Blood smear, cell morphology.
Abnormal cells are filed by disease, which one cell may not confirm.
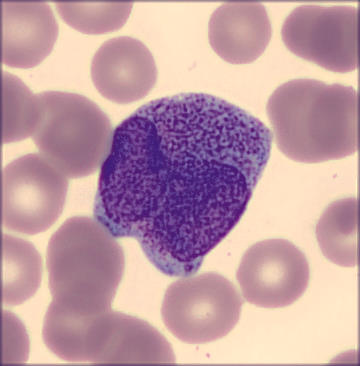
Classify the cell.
This is an acute promyelocytic leukemia (AML-M3) cell.